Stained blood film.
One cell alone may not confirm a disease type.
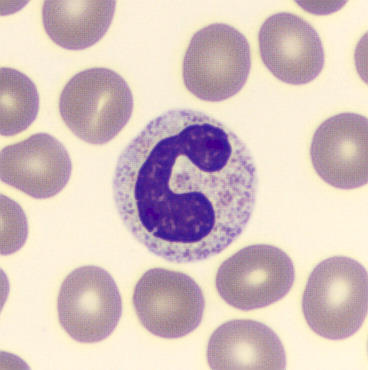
Neutrophil.